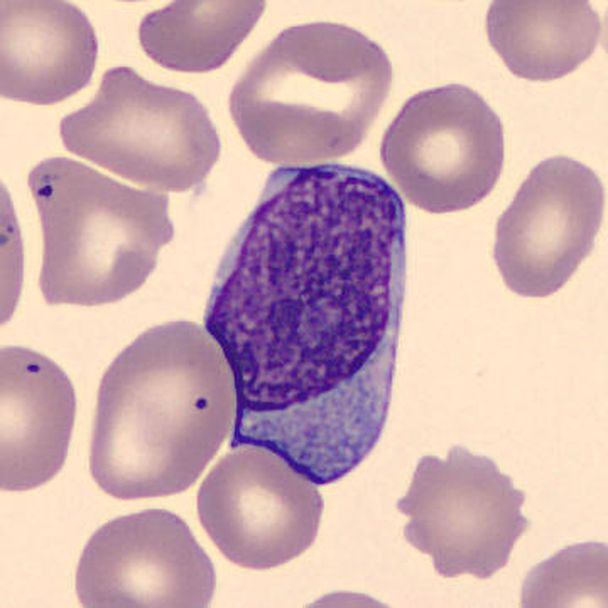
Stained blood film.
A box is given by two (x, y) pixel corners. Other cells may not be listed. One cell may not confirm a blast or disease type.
(203, 159)-(413, 488): myeloblast